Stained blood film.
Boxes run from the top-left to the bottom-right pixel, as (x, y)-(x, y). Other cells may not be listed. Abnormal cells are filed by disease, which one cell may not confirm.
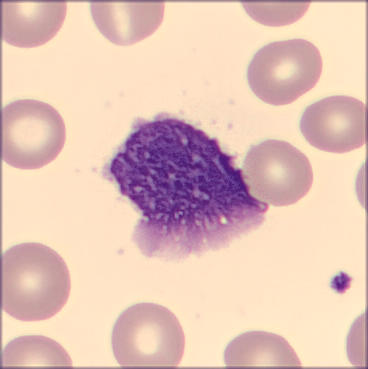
Lysed cell: (102, 112)-(265, 261)